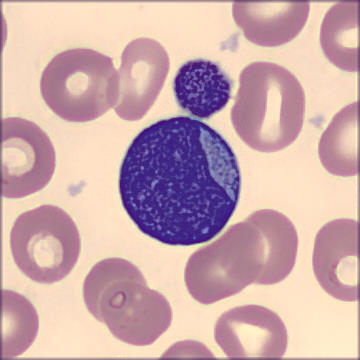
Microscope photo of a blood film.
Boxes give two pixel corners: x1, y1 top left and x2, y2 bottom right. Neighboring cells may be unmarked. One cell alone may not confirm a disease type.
Myeloblast: x1=116 y1=116 x2=244 y2=248